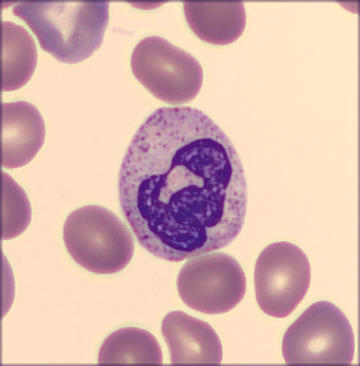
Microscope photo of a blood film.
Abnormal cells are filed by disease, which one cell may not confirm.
Neutrophil.